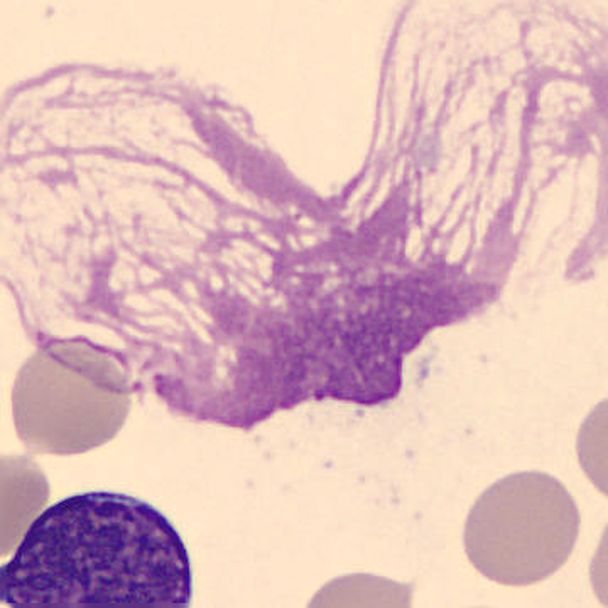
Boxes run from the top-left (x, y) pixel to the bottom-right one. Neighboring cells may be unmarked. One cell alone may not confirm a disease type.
Blood smear, cell morphology.
Lysed cell: (10, 28) to (585, 441)